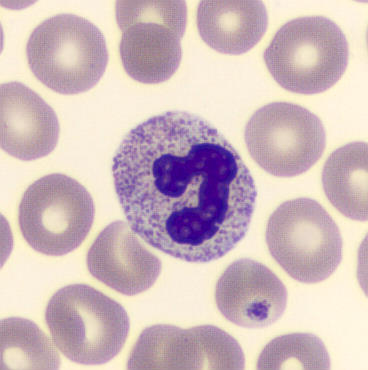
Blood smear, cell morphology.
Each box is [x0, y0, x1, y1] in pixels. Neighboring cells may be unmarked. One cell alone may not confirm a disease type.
Neutrophil: [110, 108, 259, 265]